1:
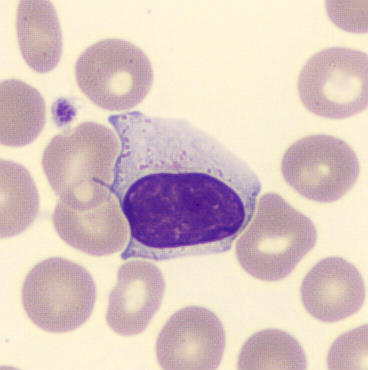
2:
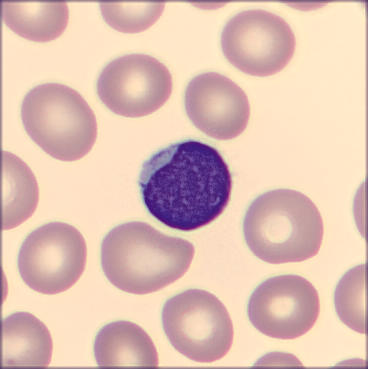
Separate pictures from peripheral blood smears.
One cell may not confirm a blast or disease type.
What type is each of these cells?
1: large granular lymphocyte
2: lymphocyte